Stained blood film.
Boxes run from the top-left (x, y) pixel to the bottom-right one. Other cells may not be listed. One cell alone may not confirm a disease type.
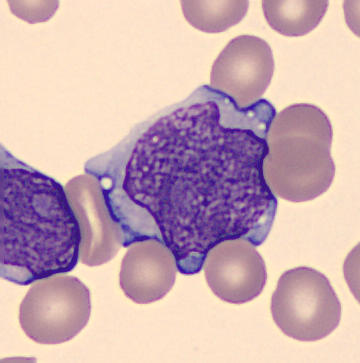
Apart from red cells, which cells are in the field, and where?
Lymphoblast: (3, 150) to (81, 297)
Lymphoblast: (89, 83) to (281, 274)